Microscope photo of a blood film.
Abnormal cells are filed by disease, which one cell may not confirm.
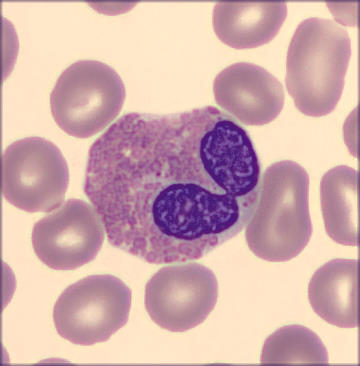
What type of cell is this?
This is an eosinophil.